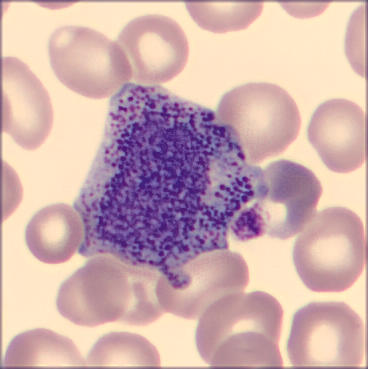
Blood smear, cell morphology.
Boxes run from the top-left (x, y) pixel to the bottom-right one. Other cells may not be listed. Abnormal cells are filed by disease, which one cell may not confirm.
(74, 82) to (256, 275): promyelocyte